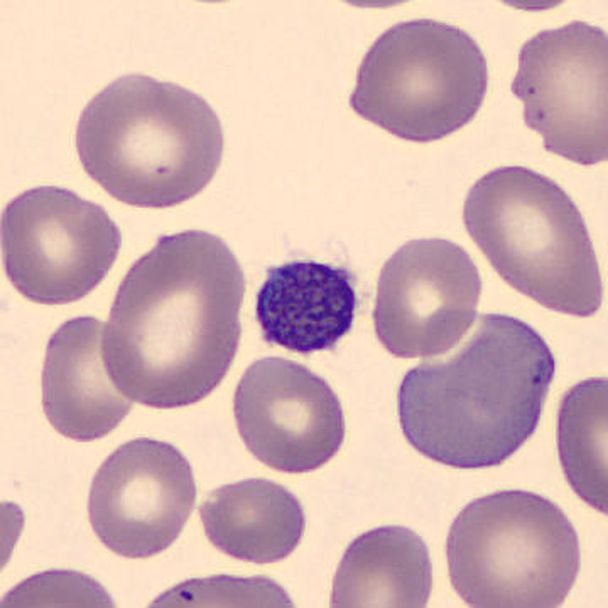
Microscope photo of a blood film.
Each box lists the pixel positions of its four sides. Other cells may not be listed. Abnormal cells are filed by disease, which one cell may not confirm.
left=253, top=259, right=359, bottom=355: giant platelet